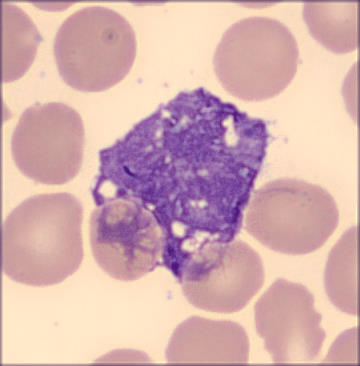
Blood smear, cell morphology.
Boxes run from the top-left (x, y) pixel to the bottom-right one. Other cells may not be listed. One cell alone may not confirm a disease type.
Lysed cell: (87, 85) to (267, 289)